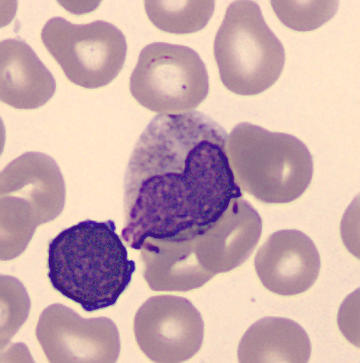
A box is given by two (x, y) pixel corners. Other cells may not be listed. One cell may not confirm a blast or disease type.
Microscope photo of a blood film.
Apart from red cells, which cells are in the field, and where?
Lymphocyte: (22, 213)-(129, 310)
Metamyelocyte: (121, 109)-(240, 270)